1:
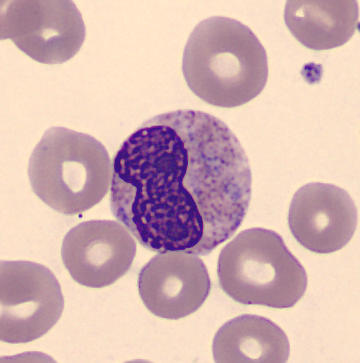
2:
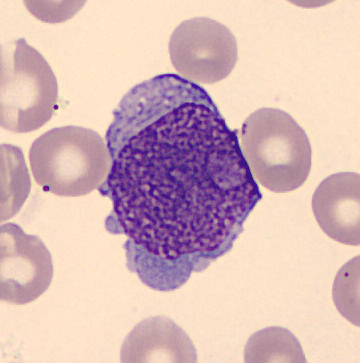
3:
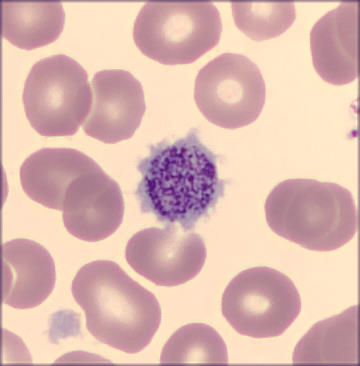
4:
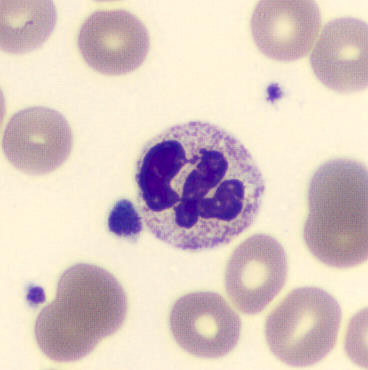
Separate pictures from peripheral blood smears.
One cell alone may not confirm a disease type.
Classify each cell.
1: metamyelocyte
2: lymphoblast
3: giant platelet
4: neutrophil